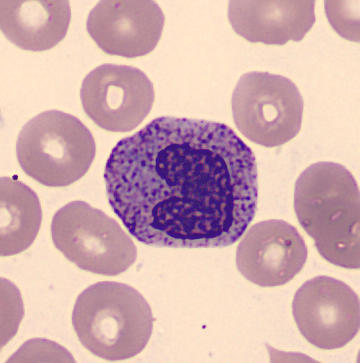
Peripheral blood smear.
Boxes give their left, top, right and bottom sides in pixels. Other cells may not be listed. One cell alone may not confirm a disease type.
Metamyelocyte: left=101, top=114, right=260, bottom=250